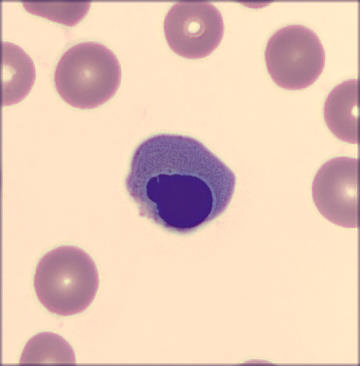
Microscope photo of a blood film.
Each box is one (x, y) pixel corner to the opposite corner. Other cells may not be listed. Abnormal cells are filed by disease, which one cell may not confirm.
Erythroblast: (125, 132) to (235, 235)